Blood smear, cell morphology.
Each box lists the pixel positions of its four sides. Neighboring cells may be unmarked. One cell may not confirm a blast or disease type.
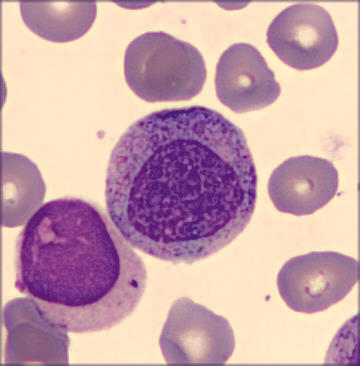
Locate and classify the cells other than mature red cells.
Lymphocyte: left=2, top=191, right=163, bottom=337
Myelocyte: left=103, top=105, right=258, bottom=264